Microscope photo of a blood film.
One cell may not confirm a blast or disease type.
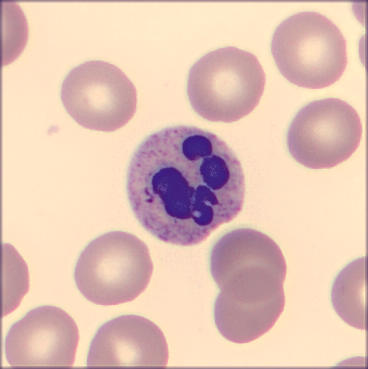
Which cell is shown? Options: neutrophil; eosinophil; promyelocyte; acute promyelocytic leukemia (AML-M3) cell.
This is a neutrophil.